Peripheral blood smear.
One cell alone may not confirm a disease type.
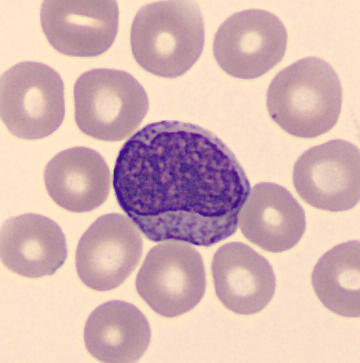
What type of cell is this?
Myelocyte.